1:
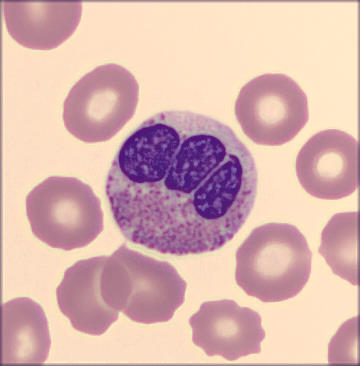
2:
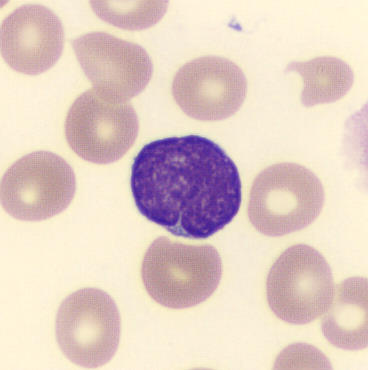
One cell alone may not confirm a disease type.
Stained blood films; one typed cell per picture, not always from one patient.
1: eosinophil
2: mantle cell lymphoma cell